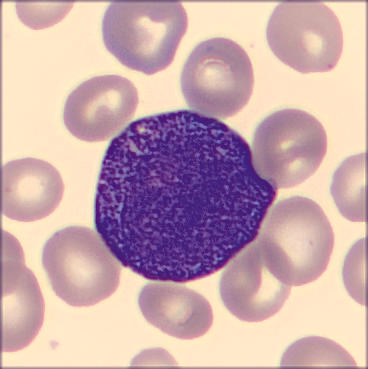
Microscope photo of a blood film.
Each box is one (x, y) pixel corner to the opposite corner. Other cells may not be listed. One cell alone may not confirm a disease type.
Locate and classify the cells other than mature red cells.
Promyelocyte: (90, 105) to (273, 284)